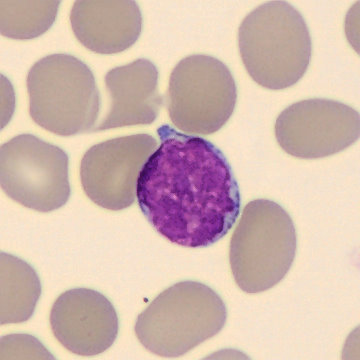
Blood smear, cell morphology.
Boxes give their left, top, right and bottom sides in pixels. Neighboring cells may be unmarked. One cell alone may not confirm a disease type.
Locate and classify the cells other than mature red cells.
Chronic lymphocytic leukemia cell: left=134, top=124, right=244, bottom=251